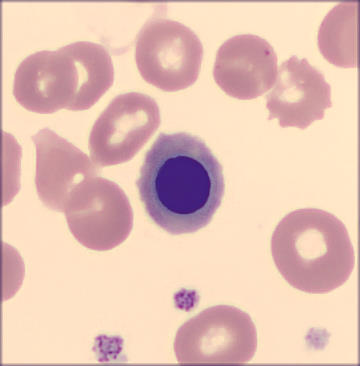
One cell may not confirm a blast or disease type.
Peripheral blood smear.
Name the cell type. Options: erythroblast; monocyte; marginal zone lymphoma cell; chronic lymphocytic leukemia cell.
Erythroblast.